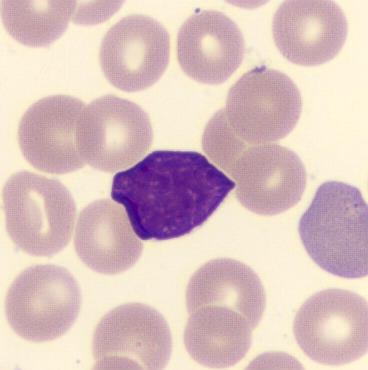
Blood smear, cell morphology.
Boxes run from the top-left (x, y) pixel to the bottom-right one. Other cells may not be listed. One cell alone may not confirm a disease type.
Follicular lymphoma cell: (111, 145) to (232, 241)